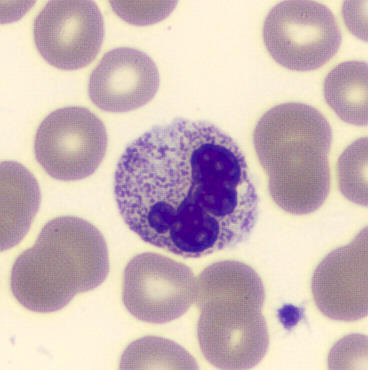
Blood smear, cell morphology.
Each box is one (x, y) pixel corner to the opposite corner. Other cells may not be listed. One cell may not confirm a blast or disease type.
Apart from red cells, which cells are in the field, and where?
Neutrophil: (110, 116) to (261, 260)